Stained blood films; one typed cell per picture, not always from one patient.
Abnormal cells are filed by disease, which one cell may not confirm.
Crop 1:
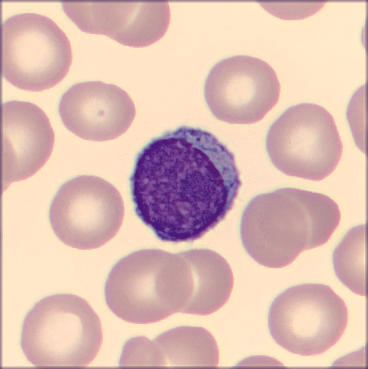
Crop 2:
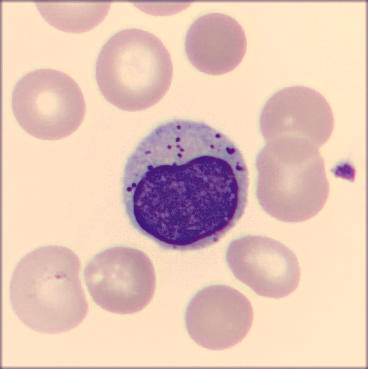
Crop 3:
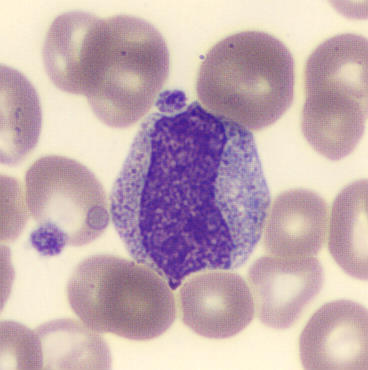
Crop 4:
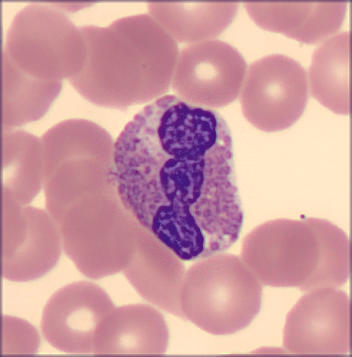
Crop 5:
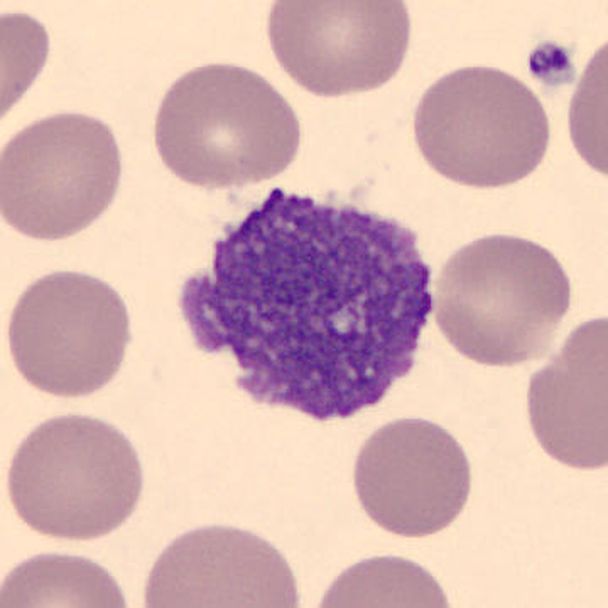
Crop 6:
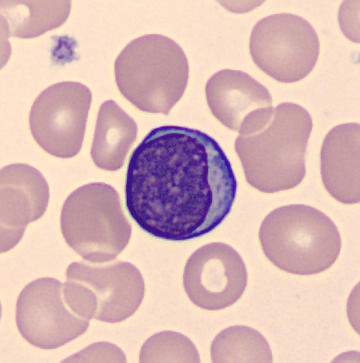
Crop 1: lymphocyte
Crop 2: large granular lymphocyte
Crop 3: metamyelocyte
Crop 4: eosinophil
Crop 5: lysed cell
Crop 6: hyperbasophilic/activated lymphocyte